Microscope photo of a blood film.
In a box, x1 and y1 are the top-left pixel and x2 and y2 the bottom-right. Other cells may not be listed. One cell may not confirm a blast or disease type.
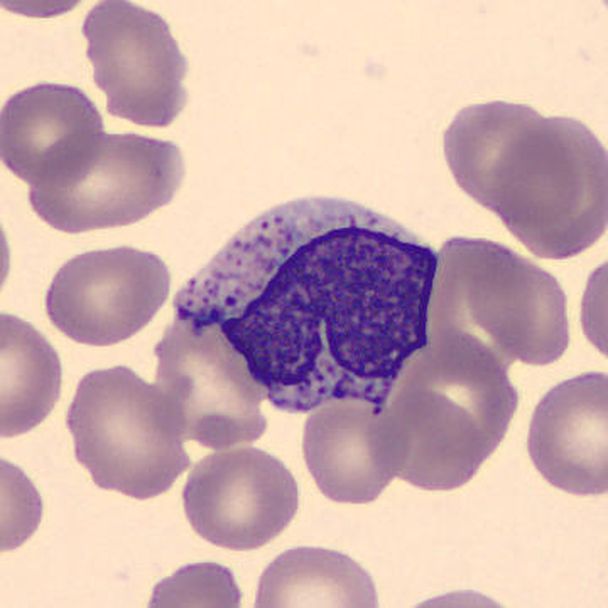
Metamyelocyte: x1=163 y1=193 x2=436 y2=415